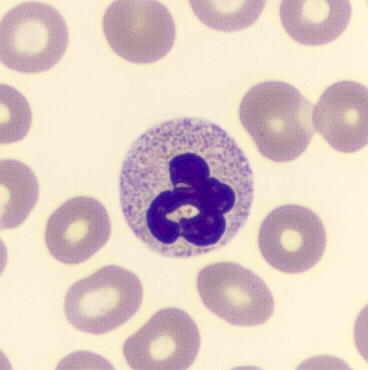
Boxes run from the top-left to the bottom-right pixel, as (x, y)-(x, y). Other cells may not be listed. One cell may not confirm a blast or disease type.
Blood smear, cell morphology.
Neutrophil: (116, 115)-(258, 262)